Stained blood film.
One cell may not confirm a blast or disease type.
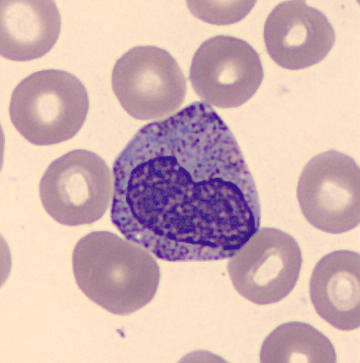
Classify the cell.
The cell is a metamyelocyte.